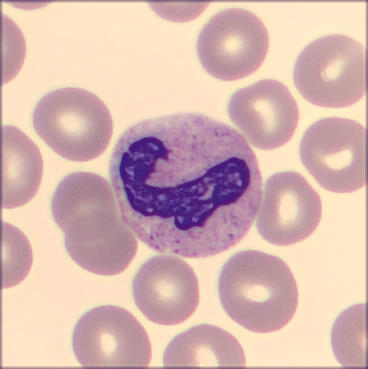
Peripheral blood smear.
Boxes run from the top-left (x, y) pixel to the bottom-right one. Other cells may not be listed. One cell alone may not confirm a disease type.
Neutrophil: (108, 109) to (264, 258)